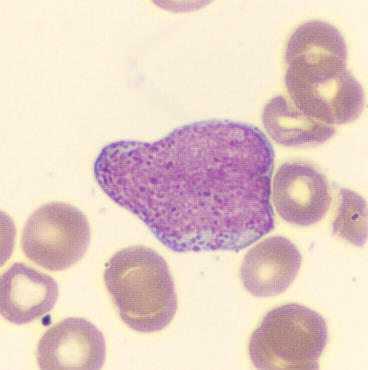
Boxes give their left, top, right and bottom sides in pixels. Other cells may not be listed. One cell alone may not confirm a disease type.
Stained blood film.
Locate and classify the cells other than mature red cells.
Acute promyelocytic leukemia (AML-M3) cell: left=91, top=117, right=278, bottom=257